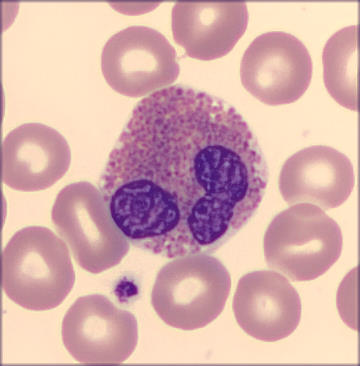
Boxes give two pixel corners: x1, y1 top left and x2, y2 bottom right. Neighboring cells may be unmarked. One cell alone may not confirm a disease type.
Stained blood film.
x1=98 y1=84 x2=269 y2=259: eosinophil